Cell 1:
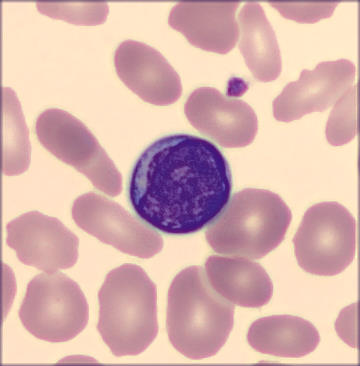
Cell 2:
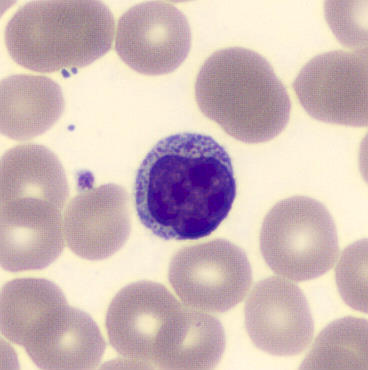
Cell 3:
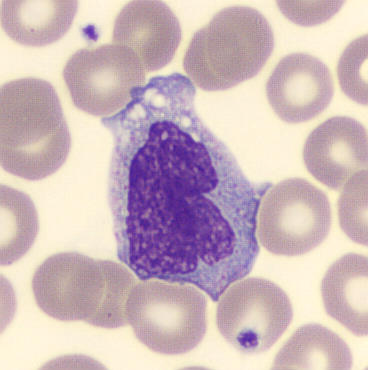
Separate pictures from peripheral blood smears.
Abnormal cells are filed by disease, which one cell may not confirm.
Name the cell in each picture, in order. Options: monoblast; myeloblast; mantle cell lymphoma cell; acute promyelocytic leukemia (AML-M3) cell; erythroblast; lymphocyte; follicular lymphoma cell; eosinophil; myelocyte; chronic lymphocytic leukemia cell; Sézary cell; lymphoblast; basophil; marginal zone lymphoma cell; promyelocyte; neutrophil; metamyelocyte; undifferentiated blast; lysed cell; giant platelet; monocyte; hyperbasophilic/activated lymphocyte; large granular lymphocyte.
Cell 1: lymphoblast
Cell 2: large granular lymphocyte
Cell 3: monocyte